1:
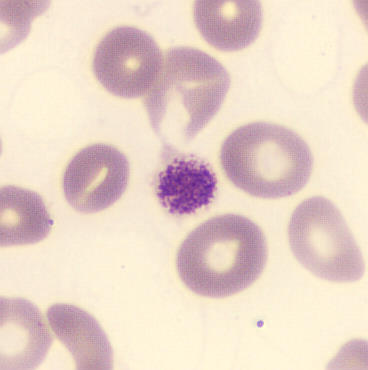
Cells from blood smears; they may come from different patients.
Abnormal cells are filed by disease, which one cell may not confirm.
Giant platelet.
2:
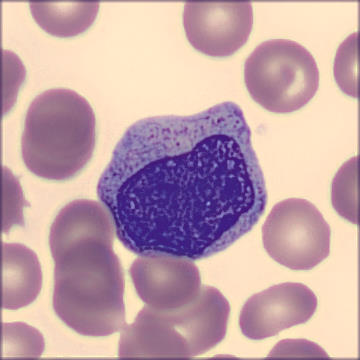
Acute promyelocytic leukemia (AML-M3) cell.
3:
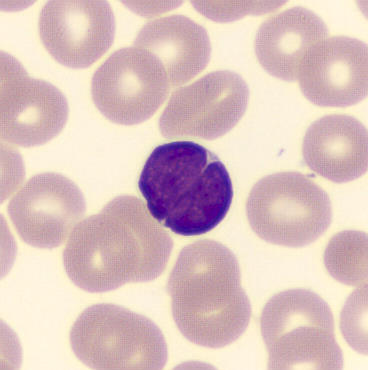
Follicular lymphoma cell.